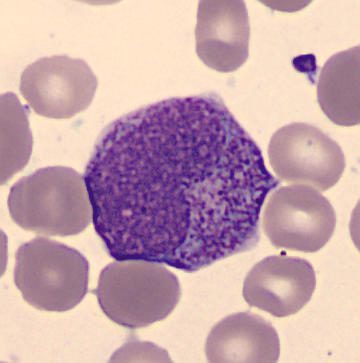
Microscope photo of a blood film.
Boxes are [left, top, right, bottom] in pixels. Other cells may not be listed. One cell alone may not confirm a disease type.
Promyelocyte: [82, 91, 272, 275]